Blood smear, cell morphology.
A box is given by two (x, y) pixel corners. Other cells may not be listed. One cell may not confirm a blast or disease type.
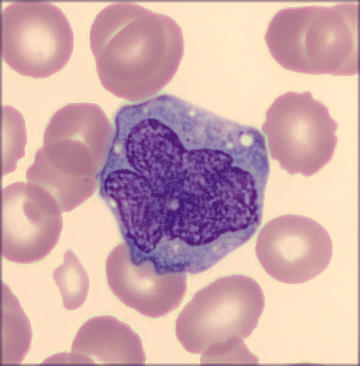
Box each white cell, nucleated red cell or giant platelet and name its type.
Monocyte: (94, 93)-(271, 276)